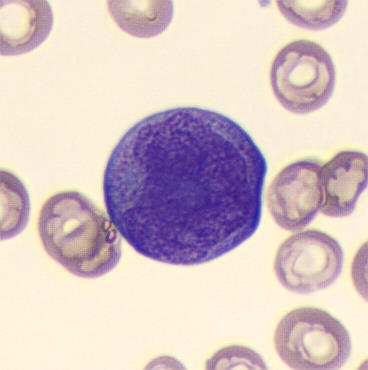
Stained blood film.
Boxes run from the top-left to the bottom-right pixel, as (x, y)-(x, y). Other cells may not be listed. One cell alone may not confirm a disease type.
Acute promyelocytic leukemia (AML-M3) cell: (99, 103)-(271, 270)